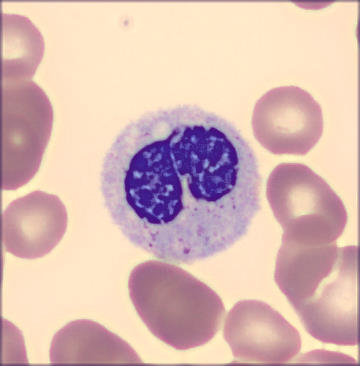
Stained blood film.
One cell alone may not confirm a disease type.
Classified as a neutrophil.